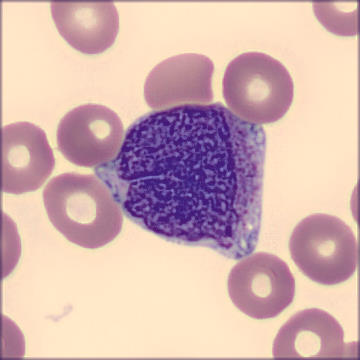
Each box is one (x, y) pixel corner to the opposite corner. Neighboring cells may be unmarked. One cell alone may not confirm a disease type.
Microscope photo of a blood film.
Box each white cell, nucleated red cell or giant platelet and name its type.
Acute promyelocytic leukemia (AML-M3) cell: (96, 101) to (269, 260)